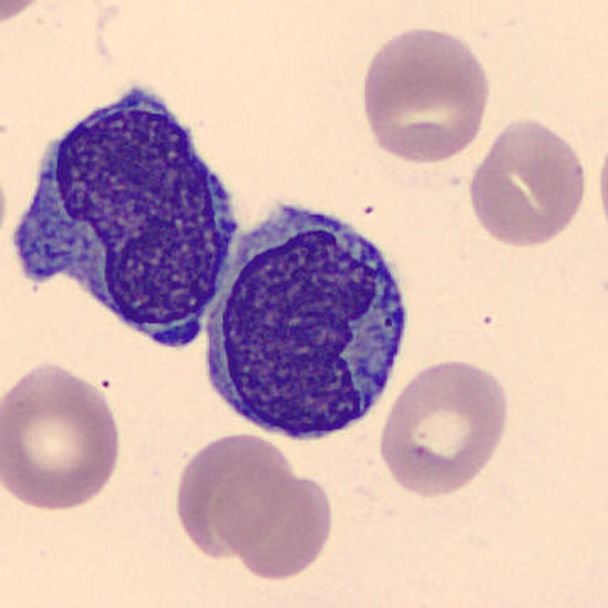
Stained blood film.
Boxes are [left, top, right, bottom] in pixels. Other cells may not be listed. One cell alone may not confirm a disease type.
Lymphocyte: [13, 85, 243, 348]
Lymphocyte: [207, 200, 410, 443]